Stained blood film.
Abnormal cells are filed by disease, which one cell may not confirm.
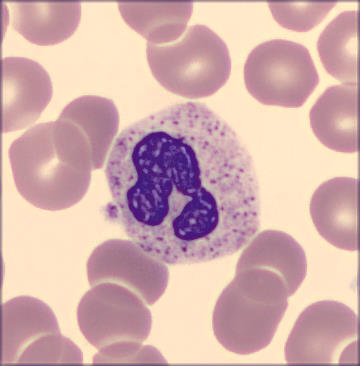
Cell type: neutrophil.